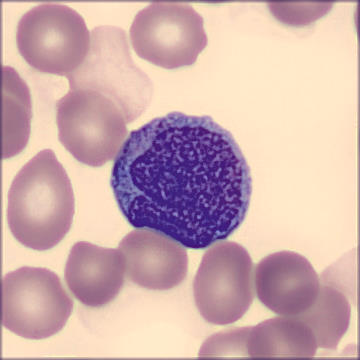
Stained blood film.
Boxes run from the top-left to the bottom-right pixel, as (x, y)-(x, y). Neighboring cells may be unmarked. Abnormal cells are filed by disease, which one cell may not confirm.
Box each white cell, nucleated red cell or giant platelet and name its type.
Acute promyelocytic leukemia (AML-M3) cell: (109, 109)-(254, 251)